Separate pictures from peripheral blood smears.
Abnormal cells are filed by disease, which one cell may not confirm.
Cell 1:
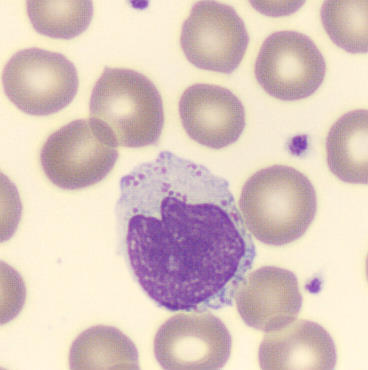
Large granular lymphocyte.
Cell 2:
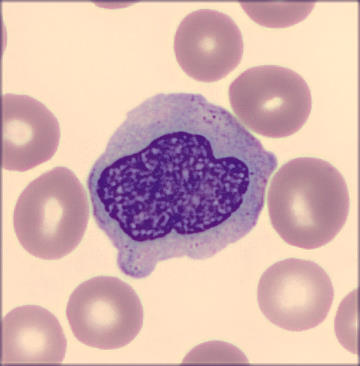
Monocyte.
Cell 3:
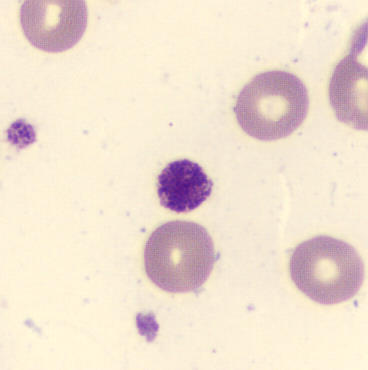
Giant platelet.